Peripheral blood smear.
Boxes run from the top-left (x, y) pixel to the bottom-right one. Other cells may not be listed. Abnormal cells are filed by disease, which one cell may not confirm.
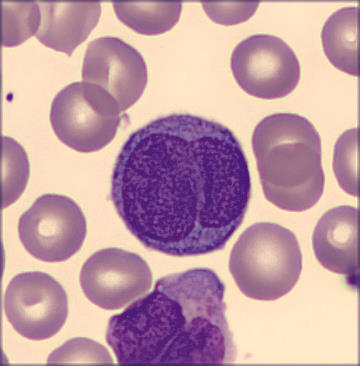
(98, 276) to (257, 359): acute promyelocytic leukemia (AML-M3) cell
(108, 112) to (253, 259): acute promyelocytic leukemia (AML-M3) cell